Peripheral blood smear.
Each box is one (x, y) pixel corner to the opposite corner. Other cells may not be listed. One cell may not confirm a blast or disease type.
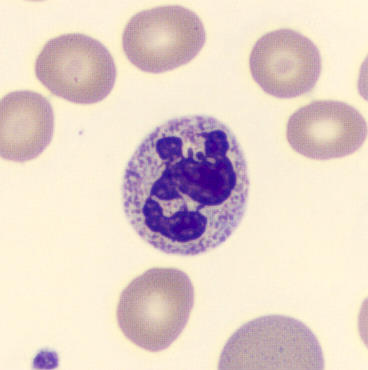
(120, 111) to (254, 260): neutrophil